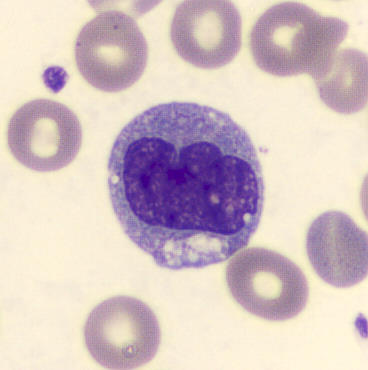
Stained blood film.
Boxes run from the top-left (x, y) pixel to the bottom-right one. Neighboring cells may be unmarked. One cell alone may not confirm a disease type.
Monocyte: (104, 99) to (269, 273)